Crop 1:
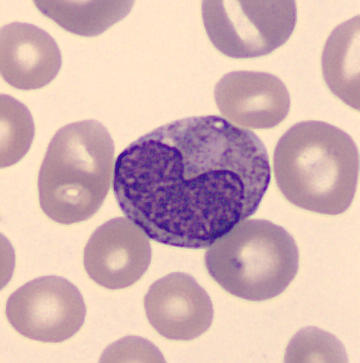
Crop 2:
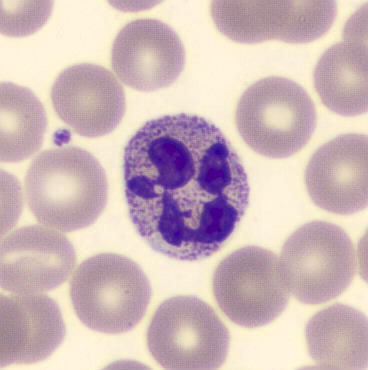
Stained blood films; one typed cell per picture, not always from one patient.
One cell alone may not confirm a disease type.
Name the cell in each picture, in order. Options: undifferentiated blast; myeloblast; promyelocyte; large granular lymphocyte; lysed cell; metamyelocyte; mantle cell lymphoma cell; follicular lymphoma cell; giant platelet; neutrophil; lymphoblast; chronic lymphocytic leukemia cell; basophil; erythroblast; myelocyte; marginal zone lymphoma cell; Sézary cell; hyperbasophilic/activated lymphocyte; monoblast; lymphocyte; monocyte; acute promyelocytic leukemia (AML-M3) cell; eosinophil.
Crop 1: metamyelocyte
Crop 2: neutrophil